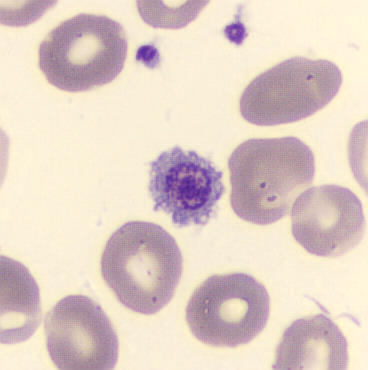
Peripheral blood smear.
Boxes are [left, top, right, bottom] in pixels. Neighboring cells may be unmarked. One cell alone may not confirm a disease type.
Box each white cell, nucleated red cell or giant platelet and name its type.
Giant platelet: [145, 144, 225, 230]